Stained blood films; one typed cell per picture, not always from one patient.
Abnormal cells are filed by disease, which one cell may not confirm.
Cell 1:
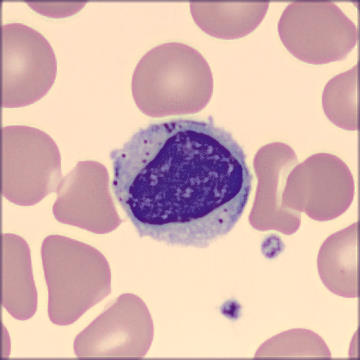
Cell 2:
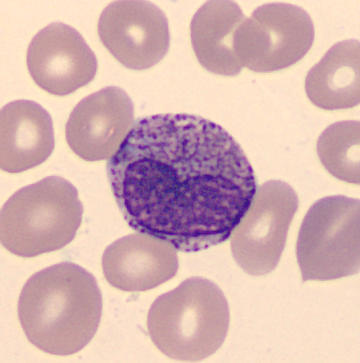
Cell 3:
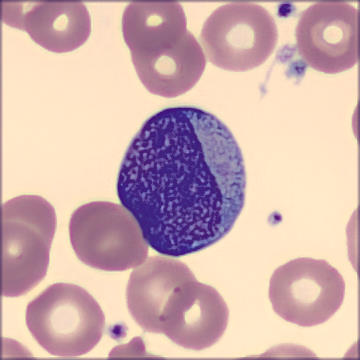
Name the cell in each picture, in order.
Cell 1: large granular lymphocyte
Cell 2: metamyelocyte
Cell 3: myeloblast